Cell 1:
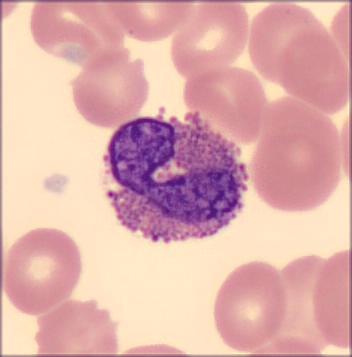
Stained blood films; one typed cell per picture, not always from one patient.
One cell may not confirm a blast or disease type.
Eosinophil.
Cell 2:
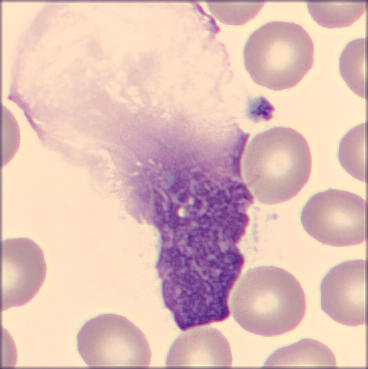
Lysed cell.
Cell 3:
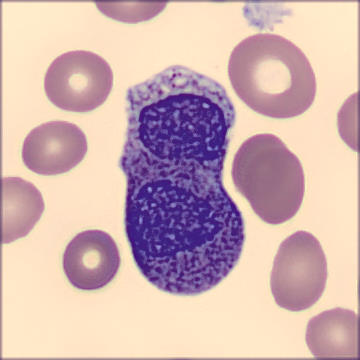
Acute promyelocytic leukemia (AML-M3) cell.
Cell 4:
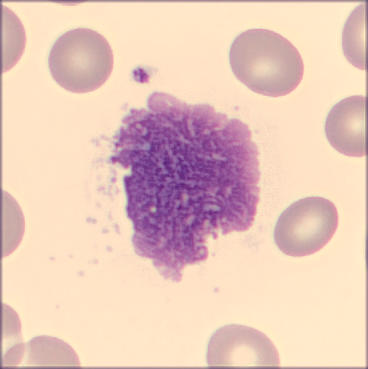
Lysed cell.
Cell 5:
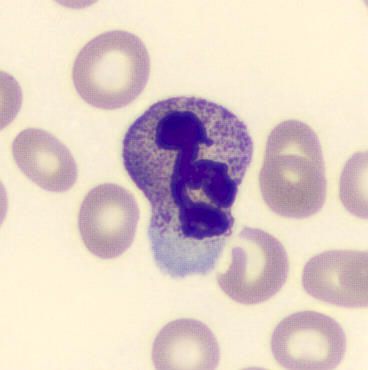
Neutrophil.
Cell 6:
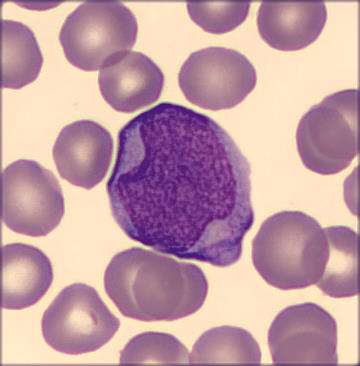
Acute promyelocytic leukemia (AML-M3) cell.
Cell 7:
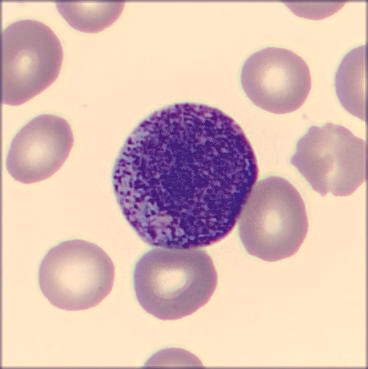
Myelocyte.
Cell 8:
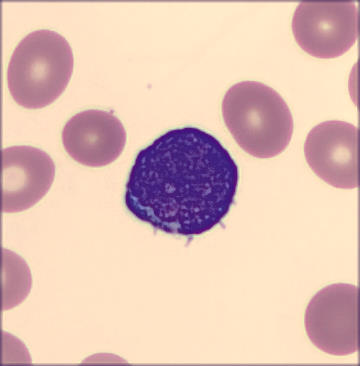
Lymphoblast.